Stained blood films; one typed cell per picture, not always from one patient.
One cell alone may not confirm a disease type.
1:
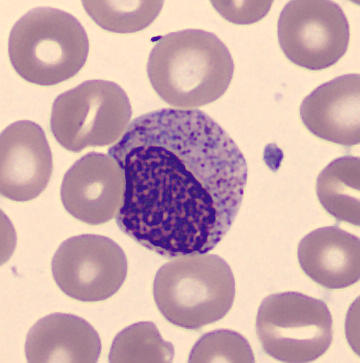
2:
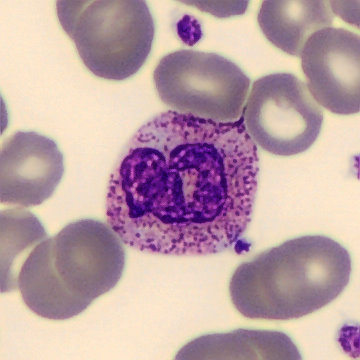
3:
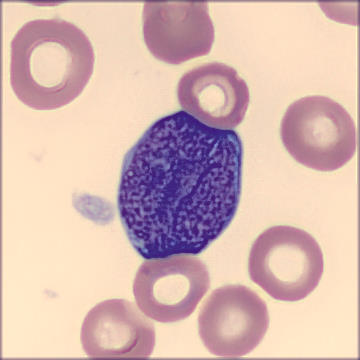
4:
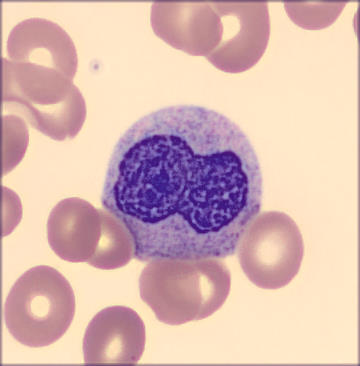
1: myelocyte
2: neutrophil
3: undifferentiated blast
4: metamyelocyte